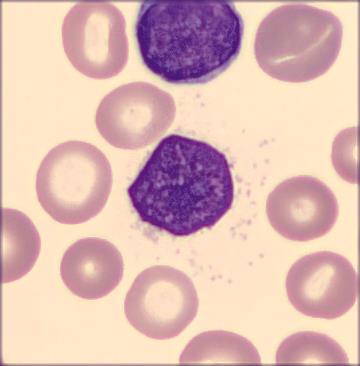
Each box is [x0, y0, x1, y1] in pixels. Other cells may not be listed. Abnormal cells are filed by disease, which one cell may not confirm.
Microscope photo of a blood film.
Chronic lymphocytic leukemia cell: [133, 0, 242, 84]